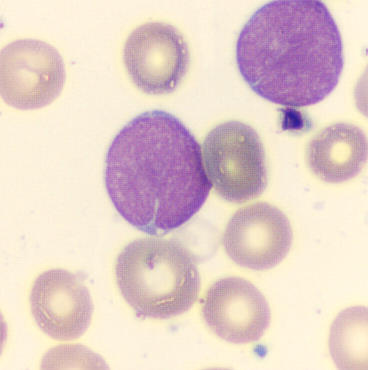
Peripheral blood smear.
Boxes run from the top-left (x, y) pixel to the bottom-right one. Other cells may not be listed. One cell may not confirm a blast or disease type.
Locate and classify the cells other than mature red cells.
Lymphoblast: (100, 105) to (214, 237)
Lymphoblast: (223, 0) to (334, 113)